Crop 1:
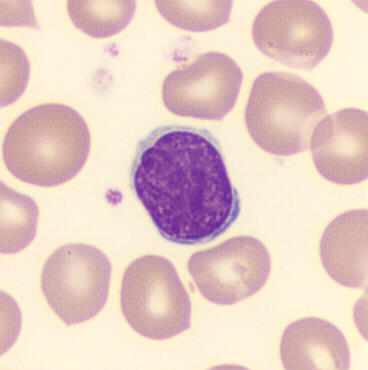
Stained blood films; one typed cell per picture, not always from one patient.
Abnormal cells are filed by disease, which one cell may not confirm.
Sézary cell.
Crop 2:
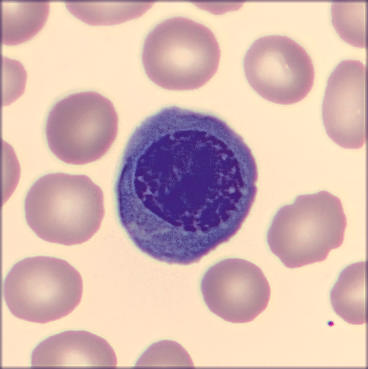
Erythroblast.
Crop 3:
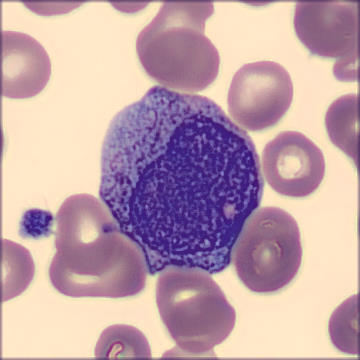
Acute promyelocytic leukemia (AML-M3) cell.
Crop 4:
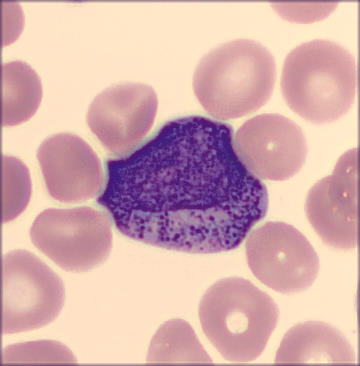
Myelocyte.
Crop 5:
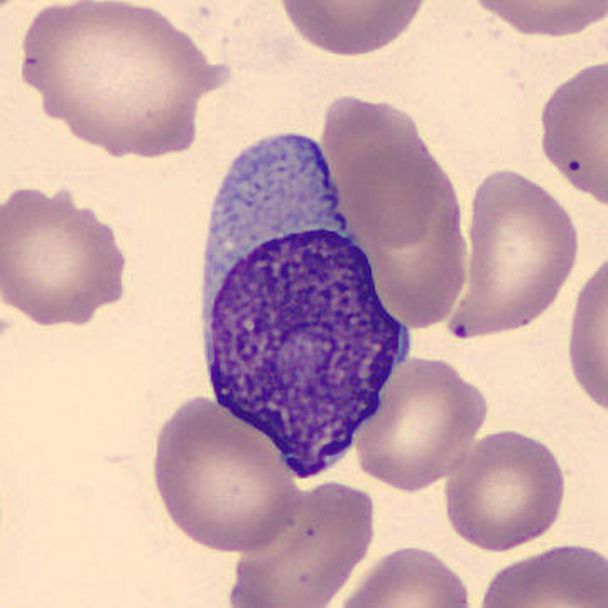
Myeloblast.
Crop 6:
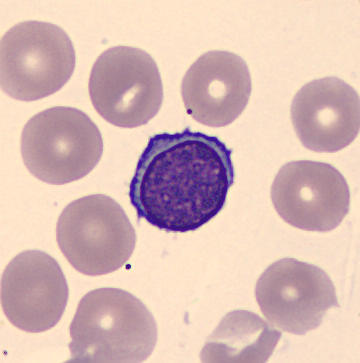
Chronic lymphocytic leukemia cell.